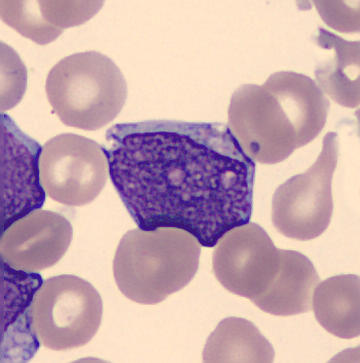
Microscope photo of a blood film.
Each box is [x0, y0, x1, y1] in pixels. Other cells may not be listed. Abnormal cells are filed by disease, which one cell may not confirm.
Myeloblast: [102, 113, 254, 248]